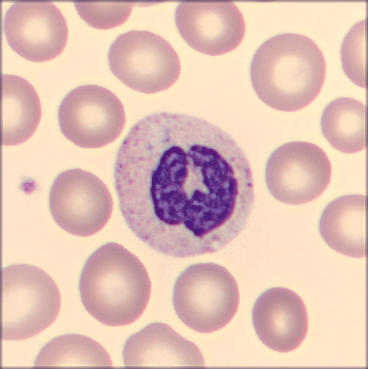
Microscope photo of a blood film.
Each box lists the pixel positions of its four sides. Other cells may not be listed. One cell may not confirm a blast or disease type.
left=111, top=110, right=253, bottom=260: neutrophil